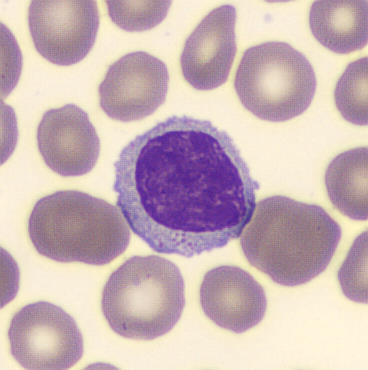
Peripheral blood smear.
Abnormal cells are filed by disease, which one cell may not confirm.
Lymphocyte.